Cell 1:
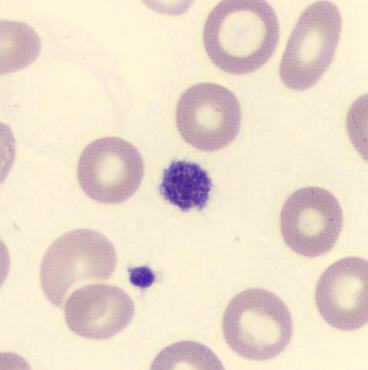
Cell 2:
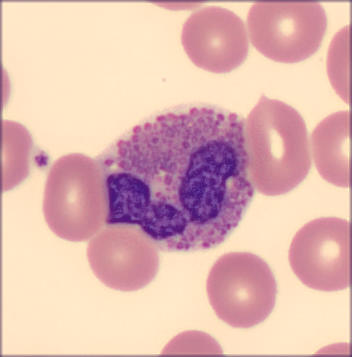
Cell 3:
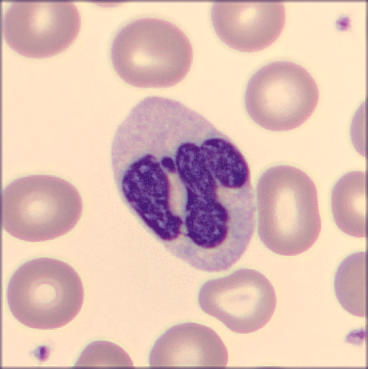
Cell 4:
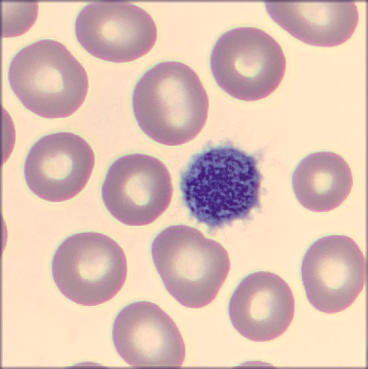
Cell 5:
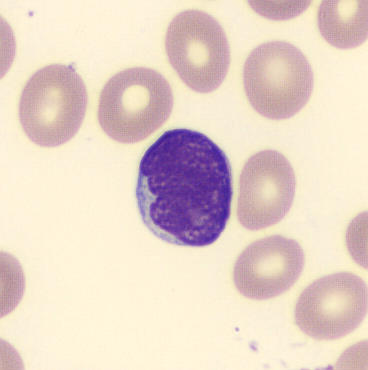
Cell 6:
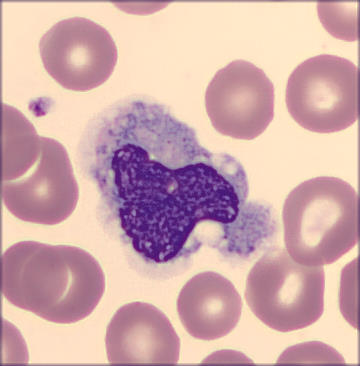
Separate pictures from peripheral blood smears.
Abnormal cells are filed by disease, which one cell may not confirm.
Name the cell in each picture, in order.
Cell 1: giant platelet
Cell 2: eosinophil
Cell 3: neutrophil
Cell 4: giant platelet
Cell 5: mantle cell lymphoma cell
Cell 6: monocyte